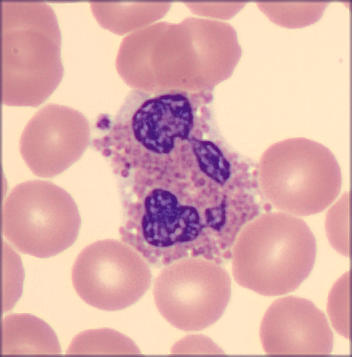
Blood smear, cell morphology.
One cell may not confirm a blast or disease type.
Eosinophil.